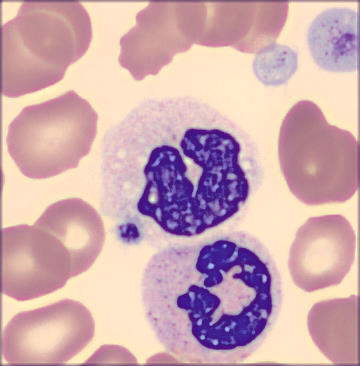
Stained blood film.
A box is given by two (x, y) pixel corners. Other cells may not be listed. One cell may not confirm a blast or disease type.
Neutrophil: (96, 96)-(259, 247)
Neutrophil: (138, 229)-(282, 366)